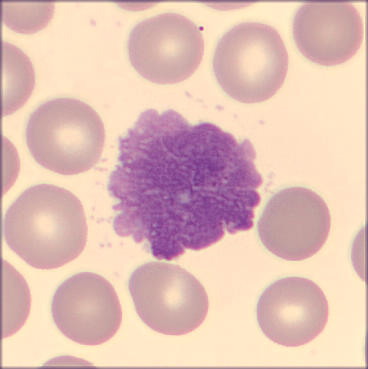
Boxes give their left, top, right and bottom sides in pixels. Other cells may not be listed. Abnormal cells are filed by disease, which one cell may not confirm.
Peripheral blood smear.
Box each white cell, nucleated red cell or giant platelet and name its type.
Lysed cell: left=107, top=111, right=261, bottom=260